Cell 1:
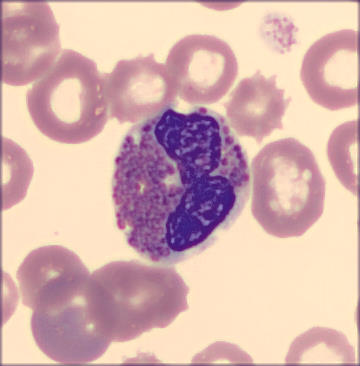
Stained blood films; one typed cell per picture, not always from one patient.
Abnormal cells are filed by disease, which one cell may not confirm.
Eosinophil.
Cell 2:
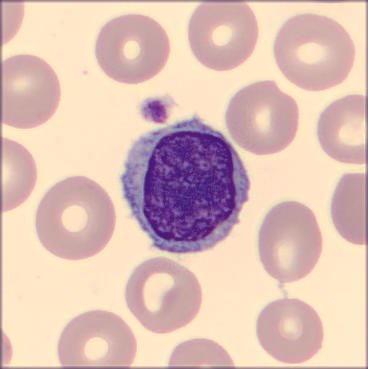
Chronic lymphocytic leukemia cell.